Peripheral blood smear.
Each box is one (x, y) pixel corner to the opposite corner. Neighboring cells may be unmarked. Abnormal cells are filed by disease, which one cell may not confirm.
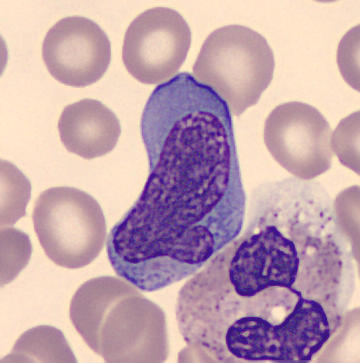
(108, 67) to (247, 296): hyperbasophilic/activated lymphocyte